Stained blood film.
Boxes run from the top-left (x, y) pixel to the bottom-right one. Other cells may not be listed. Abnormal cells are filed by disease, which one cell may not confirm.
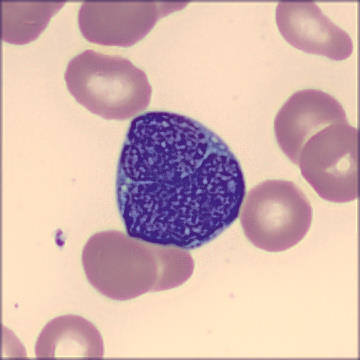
Undifferentiated blast: (113, 105) to (246, 252)